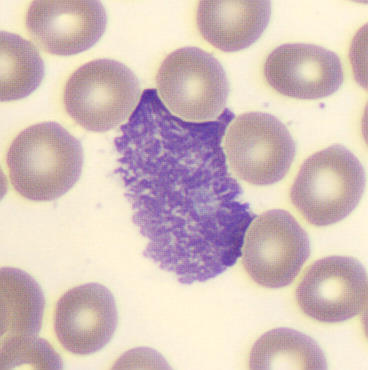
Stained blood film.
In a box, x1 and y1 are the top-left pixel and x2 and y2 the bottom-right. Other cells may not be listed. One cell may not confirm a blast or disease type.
Lysed cell: x1=106 y1=86 x2=256 y2=290